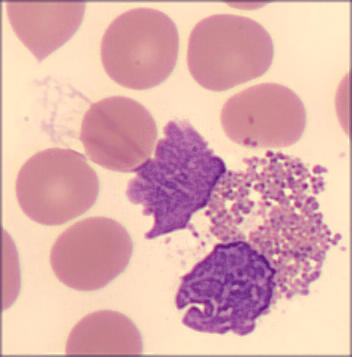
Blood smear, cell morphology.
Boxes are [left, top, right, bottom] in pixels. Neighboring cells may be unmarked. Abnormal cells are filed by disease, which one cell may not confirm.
[127, 120, 226, 238]: eosinophil
[140, 131, 331, 337]: eosinophil